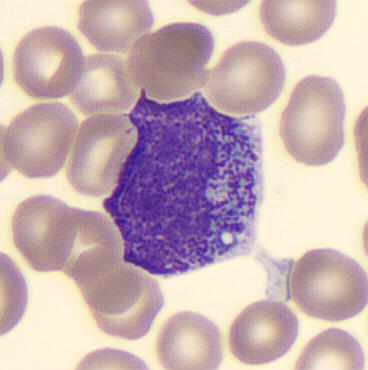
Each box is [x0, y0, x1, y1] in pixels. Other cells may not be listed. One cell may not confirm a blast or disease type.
Peripheral blood smear.
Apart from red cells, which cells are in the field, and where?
Promyelocyte: [103, 88, 272, 278]